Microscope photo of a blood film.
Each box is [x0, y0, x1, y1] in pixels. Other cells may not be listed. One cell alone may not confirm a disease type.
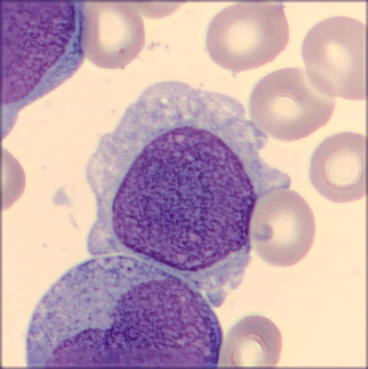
[18, 263, 226, 369]: monoblast
[86, 80, 272, 310]: monoblast